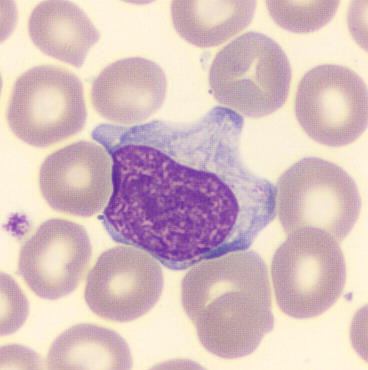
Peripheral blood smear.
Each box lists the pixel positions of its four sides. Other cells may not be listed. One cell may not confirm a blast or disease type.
left=94, top=106, right=276, bottom=272: hyperbasophilic/activated lymphocyte